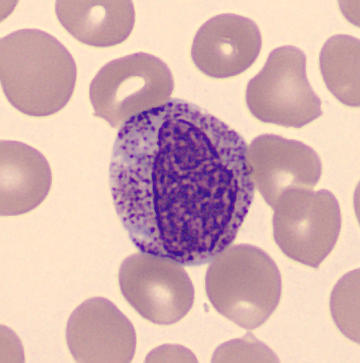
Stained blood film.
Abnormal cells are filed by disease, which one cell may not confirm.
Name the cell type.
Myelocyte.